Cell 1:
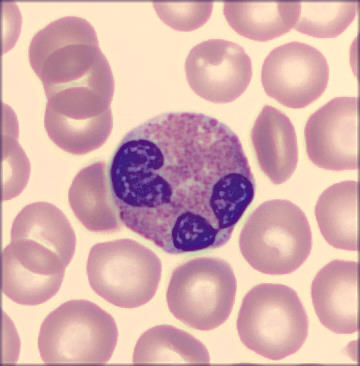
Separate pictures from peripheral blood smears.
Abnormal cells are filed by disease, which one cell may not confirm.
Eosinophil.
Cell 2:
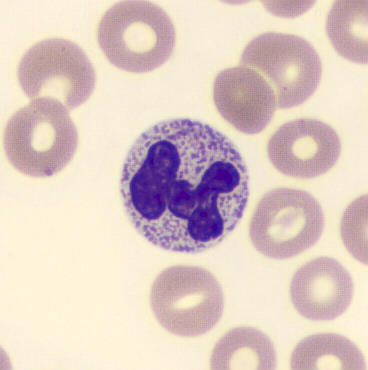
Neutrophil.
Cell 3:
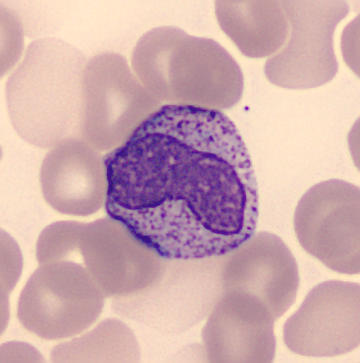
Metamyelocyte.